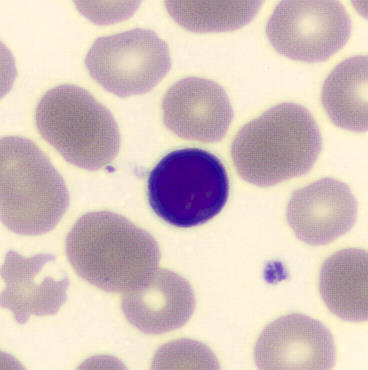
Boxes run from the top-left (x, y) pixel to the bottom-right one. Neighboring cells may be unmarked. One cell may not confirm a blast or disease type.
Stained blood film.
Chronic lymphocytic leukemia cell: (143, 144) to (232, 228)